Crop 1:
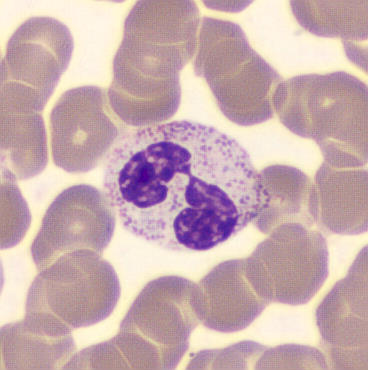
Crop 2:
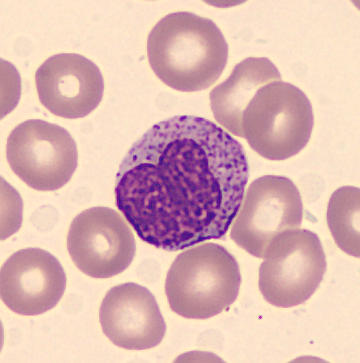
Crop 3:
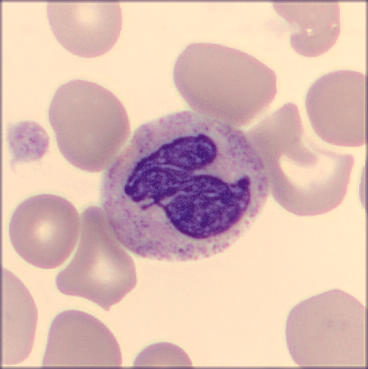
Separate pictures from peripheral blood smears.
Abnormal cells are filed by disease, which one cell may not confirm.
Crop 1: neutrophil
Crop 2: myelocyte
Crop 3: neutrophil